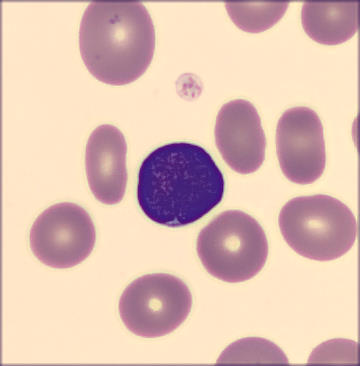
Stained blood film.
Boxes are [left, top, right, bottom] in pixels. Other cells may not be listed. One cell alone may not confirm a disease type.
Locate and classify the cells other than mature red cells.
Follicular lymphoma cell: [133, 137, 223, 228]